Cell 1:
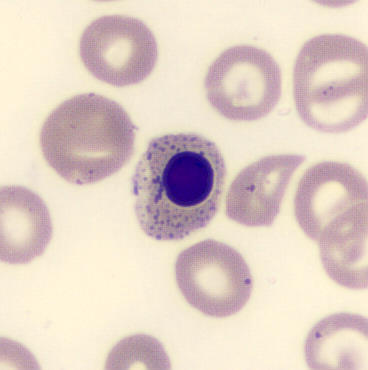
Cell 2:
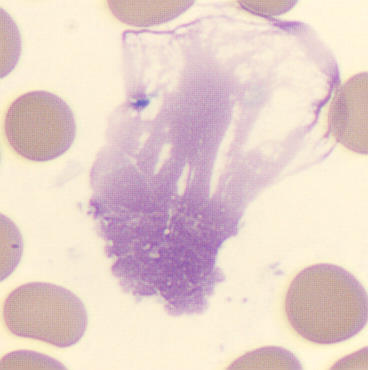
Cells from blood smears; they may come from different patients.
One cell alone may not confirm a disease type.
Cell 1: erythroblast
Cell 2: lysed cell